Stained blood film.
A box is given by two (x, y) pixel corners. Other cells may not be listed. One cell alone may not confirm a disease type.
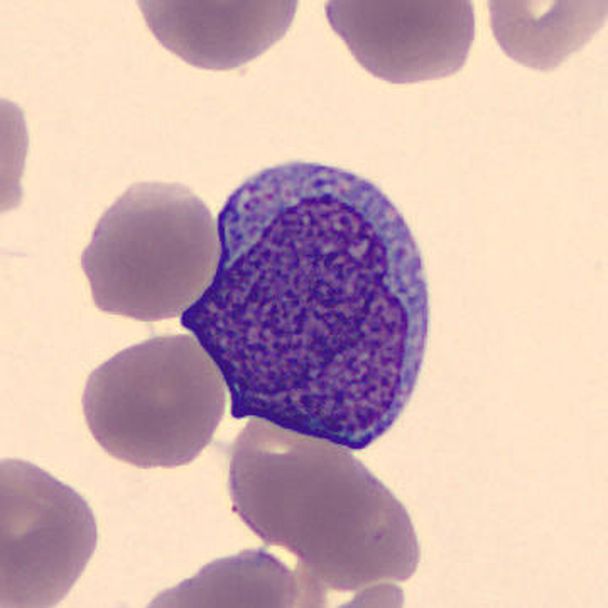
Myeloblast: (181, 162)-(435, 451)